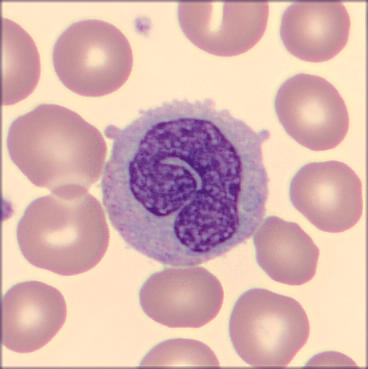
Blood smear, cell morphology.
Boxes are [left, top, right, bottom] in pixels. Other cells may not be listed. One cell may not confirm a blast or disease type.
Monocyte: [101, 96, 269, 267]